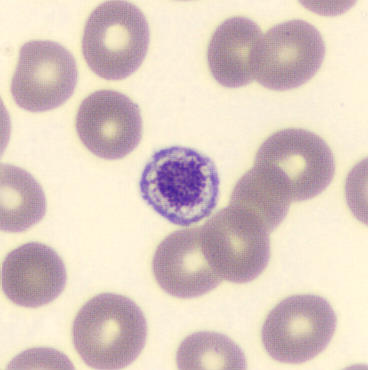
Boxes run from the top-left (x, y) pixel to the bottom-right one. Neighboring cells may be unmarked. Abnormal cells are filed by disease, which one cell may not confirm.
Peripheral blood smear.
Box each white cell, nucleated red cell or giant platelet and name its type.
Giant platelet: (137, 142) to (222, 226)